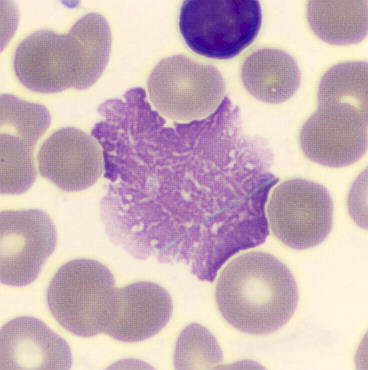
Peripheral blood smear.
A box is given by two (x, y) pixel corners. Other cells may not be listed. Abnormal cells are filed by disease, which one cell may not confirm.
Lysed cell: (92, 81)-(278, 283)